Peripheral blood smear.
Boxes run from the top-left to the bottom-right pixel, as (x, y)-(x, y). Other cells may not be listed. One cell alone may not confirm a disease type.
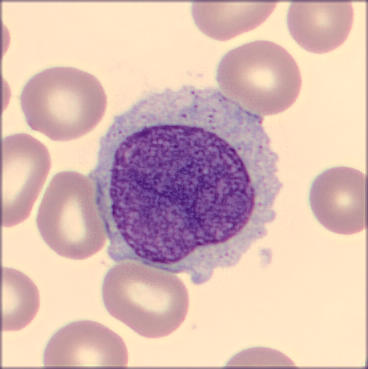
Monoblast: (90, 80)-(280, 284)